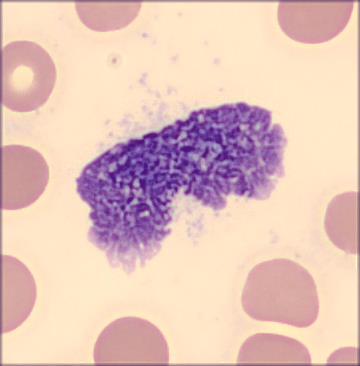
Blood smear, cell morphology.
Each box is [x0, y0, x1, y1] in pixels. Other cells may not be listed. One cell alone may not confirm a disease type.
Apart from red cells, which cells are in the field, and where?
Lysed cell: [78, 100, 284, 282]